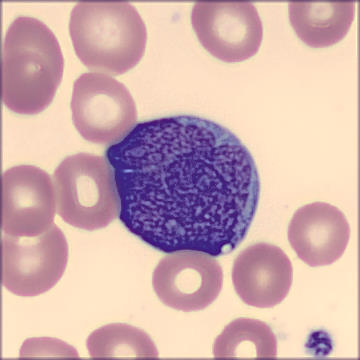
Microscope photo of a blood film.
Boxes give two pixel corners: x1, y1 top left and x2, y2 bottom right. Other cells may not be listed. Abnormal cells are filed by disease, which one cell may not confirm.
Undifferentiated blast: x1=103 y1=112 x2=261 y2=259